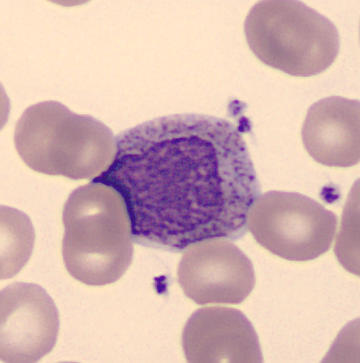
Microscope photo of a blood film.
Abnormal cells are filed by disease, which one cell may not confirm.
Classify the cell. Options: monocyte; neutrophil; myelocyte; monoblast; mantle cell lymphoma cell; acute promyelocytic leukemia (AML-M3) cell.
This is a myelocyte.